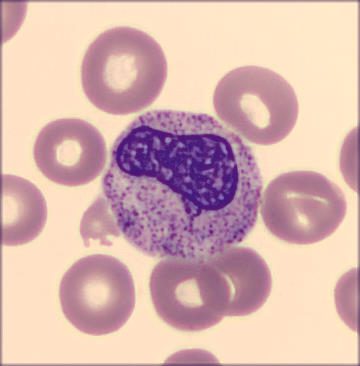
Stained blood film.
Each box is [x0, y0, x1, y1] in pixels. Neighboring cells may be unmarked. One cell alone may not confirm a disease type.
Neutrophil: [100, 107, 262, 263]